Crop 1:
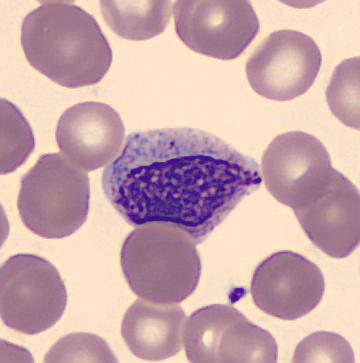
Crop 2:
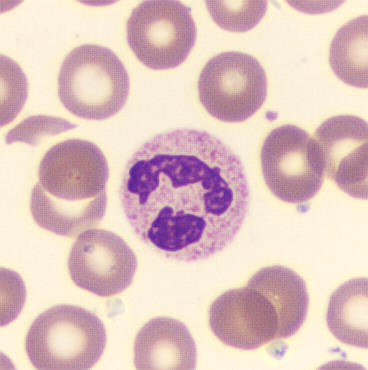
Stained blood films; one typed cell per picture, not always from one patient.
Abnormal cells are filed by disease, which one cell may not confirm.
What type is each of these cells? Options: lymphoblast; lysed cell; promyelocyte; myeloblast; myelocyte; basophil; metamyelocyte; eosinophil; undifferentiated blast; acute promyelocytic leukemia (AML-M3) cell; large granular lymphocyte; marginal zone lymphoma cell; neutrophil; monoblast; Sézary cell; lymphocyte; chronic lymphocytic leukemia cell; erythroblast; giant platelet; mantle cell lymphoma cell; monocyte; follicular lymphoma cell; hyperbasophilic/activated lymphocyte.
Crop 1: myelocyte
Crop 2: neutrophil